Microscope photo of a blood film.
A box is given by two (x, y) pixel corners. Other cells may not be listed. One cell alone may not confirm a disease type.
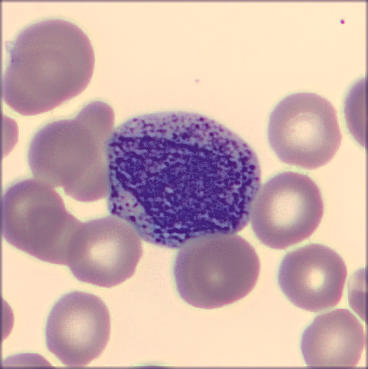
Myelocyte: (102, 106)-(261, 249)